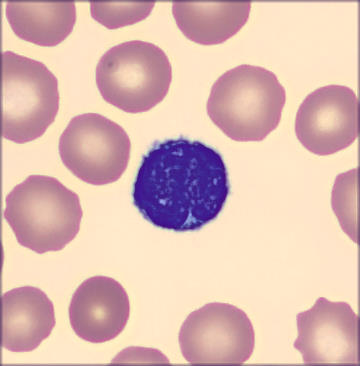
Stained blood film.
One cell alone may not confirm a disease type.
The cell is a follicular lymphoma cell.